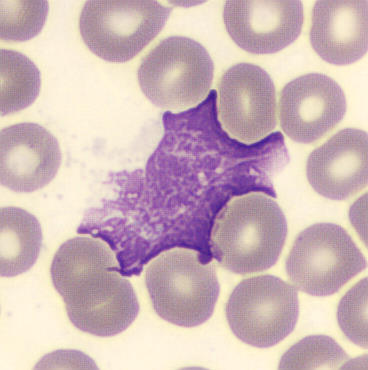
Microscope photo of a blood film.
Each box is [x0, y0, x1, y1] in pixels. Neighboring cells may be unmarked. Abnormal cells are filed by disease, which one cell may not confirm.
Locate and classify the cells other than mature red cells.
Lysed cell: [82, 96, 285, 281]